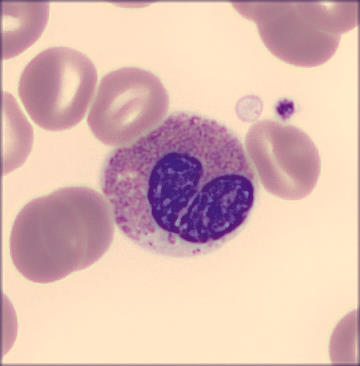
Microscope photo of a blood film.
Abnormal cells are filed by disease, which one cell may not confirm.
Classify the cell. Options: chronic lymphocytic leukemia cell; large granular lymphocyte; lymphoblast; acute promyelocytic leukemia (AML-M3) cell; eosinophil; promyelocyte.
Eosinophil.